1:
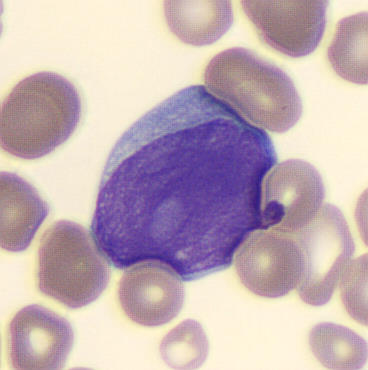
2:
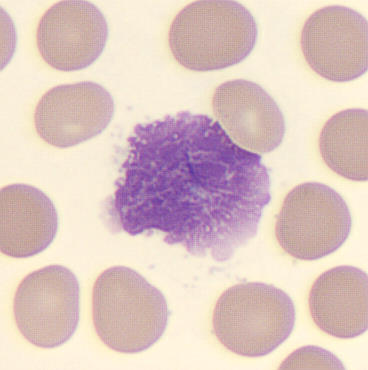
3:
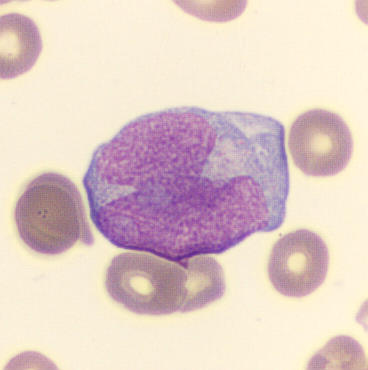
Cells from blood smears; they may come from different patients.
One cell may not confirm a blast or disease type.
1: undifferentiated blast
2: lysed cell
3: acute promyelocytic leukemia (AML-M3) cell